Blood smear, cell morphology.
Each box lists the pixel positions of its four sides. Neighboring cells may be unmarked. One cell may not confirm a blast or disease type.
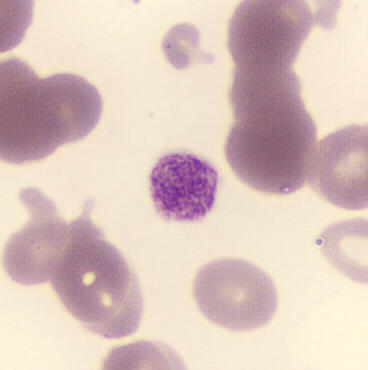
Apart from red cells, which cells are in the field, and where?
Giant platelet: left=146, top=149, right=222, bottom=223